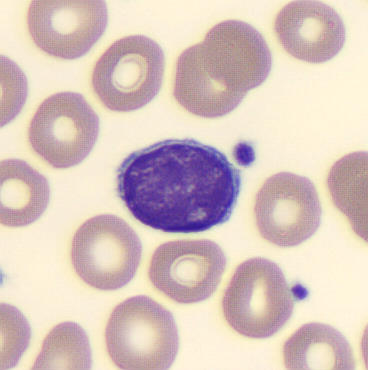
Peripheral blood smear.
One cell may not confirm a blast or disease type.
Classified as a chronic lymphocytic leukemia cell.